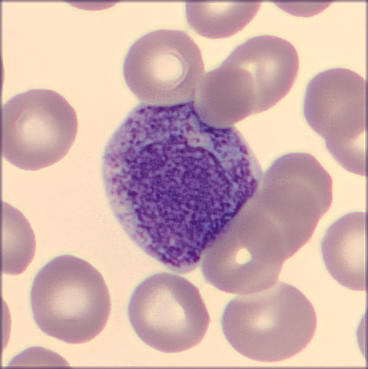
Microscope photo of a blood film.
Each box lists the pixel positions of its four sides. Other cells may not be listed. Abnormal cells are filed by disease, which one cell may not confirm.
left=98, top=101, right=260, bottom=271: promyelocyte